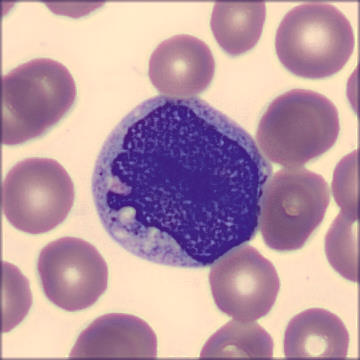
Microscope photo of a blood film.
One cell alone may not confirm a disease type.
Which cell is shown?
Acute promyelocytic leukemia (AML-M3) cell.